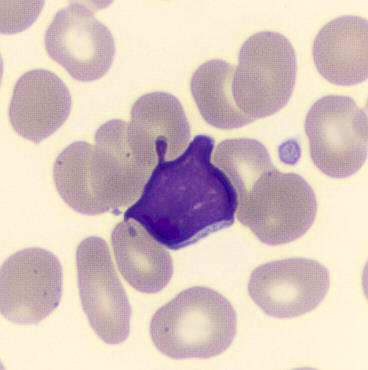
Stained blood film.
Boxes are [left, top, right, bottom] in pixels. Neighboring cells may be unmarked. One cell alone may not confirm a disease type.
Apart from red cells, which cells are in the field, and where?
Lymphocyte: [126, 136, 238, 251]